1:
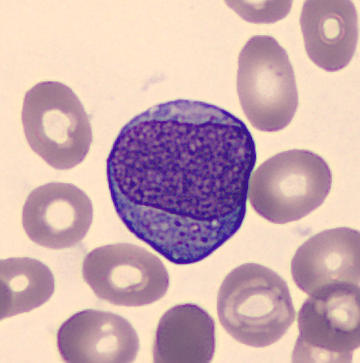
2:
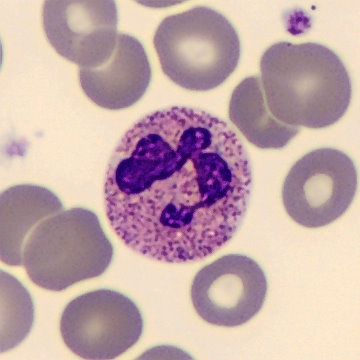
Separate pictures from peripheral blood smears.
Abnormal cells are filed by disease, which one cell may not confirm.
1: myeloblast
2: neutrophil